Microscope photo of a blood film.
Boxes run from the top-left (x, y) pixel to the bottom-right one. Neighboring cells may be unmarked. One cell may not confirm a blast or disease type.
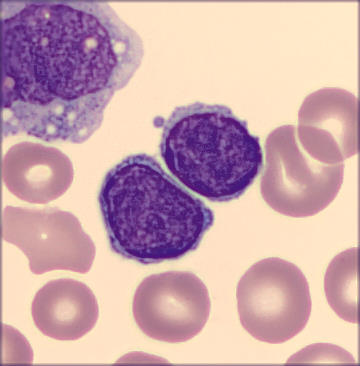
3 cells are marked: chronic lymphocytic leukemia cell (2) and monocyte (1).
Monocyte: (1, 0) to (124, 131)
Chronic lymphocytic leukemia cell: (95, 151) to (212, 265)
Chronic lymphocytic leukemia cell: (159, 100) to (262, 202)